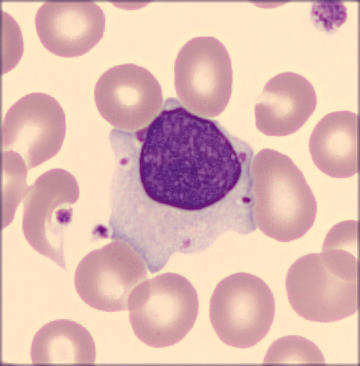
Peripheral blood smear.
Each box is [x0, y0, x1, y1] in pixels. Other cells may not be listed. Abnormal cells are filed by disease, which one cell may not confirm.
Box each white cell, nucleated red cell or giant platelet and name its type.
Large granular lymphocyte: [108, 98, 254, 273]